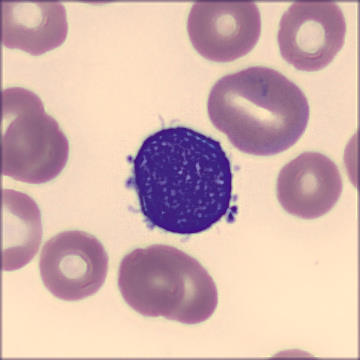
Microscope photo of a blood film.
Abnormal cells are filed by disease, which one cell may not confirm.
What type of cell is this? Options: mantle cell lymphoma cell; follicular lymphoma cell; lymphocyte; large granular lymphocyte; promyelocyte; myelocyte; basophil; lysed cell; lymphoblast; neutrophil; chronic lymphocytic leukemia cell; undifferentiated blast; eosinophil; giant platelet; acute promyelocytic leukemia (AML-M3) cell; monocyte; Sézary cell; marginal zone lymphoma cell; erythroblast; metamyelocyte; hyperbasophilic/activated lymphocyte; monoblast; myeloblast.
The cell is an undifferentiated blast.